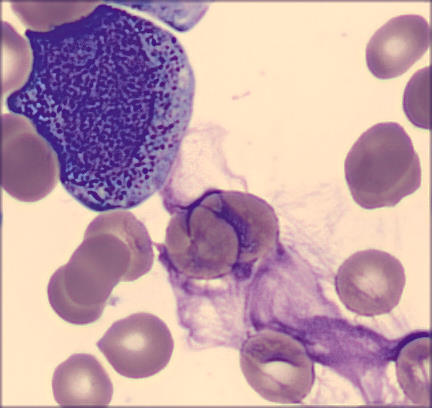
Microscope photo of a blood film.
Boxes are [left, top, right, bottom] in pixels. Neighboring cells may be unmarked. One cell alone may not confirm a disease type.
[14, 3, 200, 213]: acute promyelocytic leukemia (AML-M3) cell